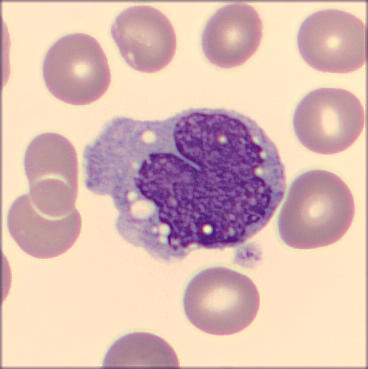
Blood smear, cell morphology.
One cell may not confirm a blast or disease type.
Monocyte.